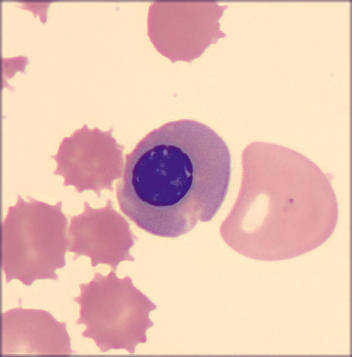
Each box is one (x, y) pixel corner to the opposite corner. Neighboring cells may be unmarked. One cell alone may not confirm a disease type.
Blood smear, cell morphology.
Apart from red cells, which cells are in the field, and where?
Erythroblast: (119, 118) to (232, 238)